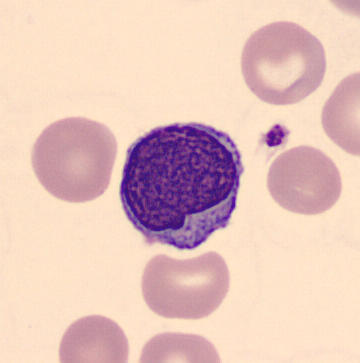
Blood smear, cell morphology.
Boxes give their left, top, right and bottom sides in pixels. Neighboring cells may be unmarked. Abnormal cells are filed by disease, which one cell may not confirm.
Marginal zone lymphoma cell: left=118, top=119, right=245, bottom=253